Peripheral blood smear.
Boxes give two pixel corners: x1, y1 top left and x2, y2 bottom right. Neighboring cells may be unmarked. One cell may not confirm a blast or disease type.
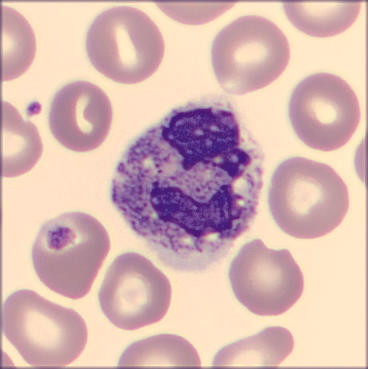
x1=108 y1=99 x2=264 y2=273: neutrophil